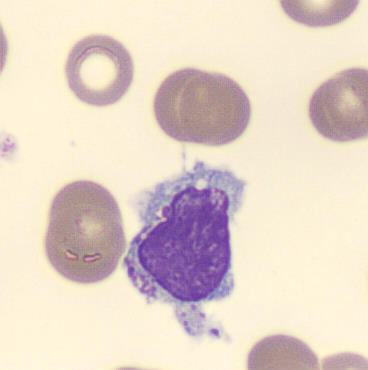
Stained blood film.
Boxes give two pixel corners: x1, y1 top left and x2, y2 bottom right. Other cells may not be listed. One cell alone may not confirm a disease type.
Large granular lymphocyte: x1=123 y1=158 x2=249 y2=309